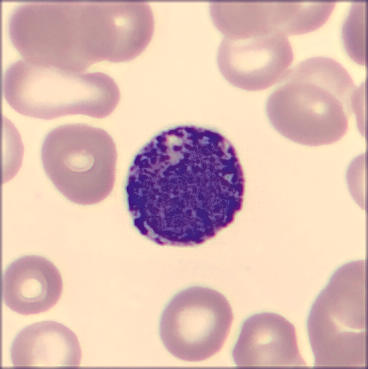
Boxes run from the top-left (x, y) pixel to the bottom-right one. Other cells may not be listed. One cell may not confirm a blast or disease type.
Peripheral blood smear.
Basophil: (122, 122) to (247, 250)